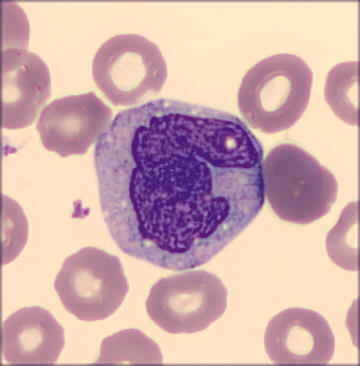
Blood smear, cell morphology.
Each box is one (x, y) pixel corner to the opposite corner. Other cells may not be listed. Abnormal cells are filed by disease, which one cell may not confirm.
(93, 96) to (264, 272): monocyte